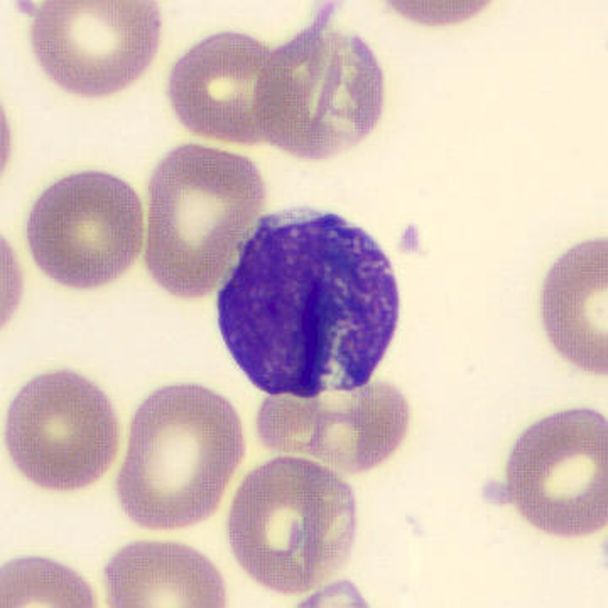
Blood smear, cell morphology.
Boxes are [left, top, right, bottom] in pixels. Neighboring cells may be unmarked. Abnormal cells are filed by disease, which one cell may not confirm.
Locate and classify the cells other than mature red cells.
Undifferentiated blast: [213, 204, 405, 402]